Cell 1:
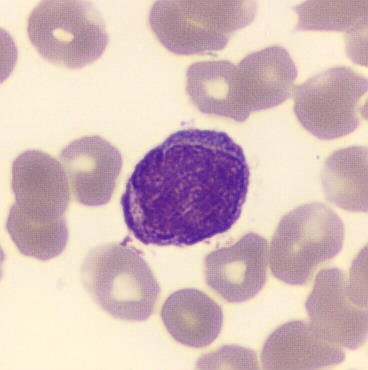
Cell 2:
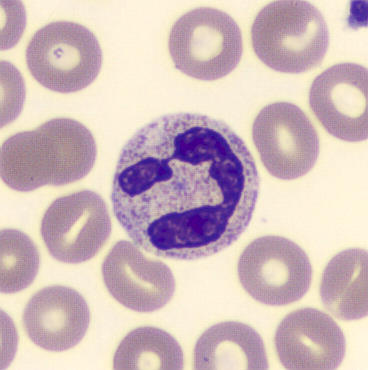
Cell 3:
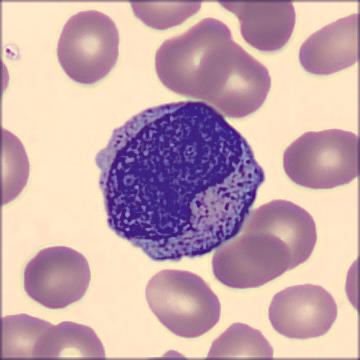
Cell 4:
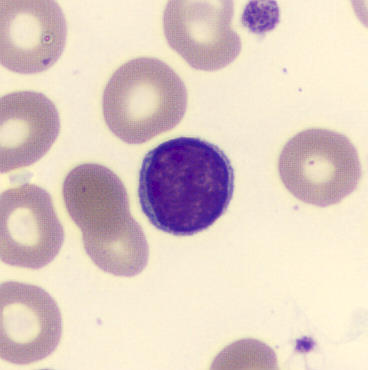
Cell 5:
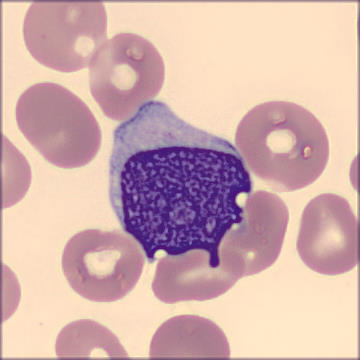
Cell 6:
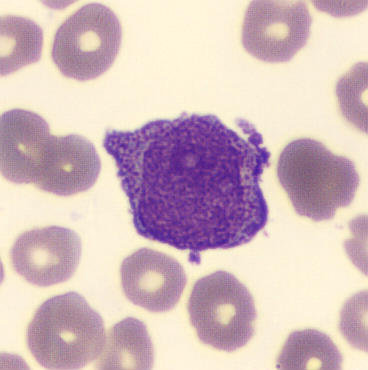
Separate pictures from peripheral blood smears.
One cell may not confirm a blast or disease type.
Cell 1: acute promyelocytic leukemia (AML-M3) cell
Cell 2: neutrophil
Cell 3: acute promyelocytic leukemia (AML-M3) cell
Cell 4: lymphocyte
Cell 5: undifferentiated blast
Cell 6: acute promyelocytic leukemia (AML-M3) cell